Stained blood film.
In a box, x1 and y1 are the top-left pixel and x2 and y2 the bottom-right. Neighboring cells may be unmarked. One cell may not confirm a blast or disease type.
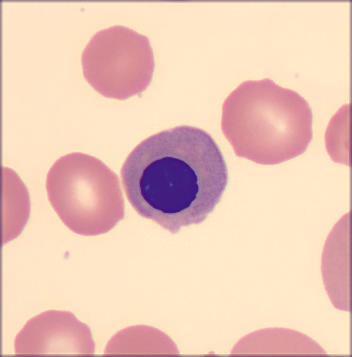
Erythroblast: x1=122 y1=124 x2=229 y2=233